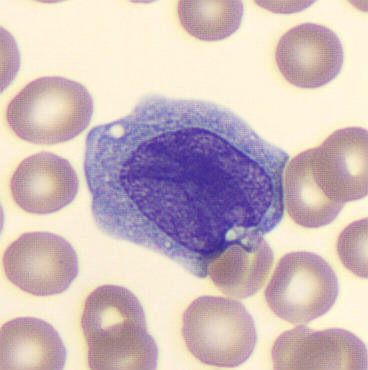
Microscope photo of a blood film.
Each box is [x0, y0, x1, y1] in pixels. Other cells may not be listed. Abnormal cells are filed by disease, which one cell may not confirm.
Monoblast: [81, 90, 286, 286]